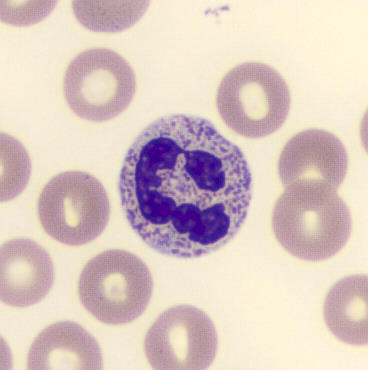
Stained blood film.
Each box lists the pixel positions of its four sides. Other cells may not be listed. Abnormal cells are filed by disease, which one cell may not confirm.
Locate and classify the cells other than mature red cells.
Neutrophil: left=116, top=111, right=256, bottom=261